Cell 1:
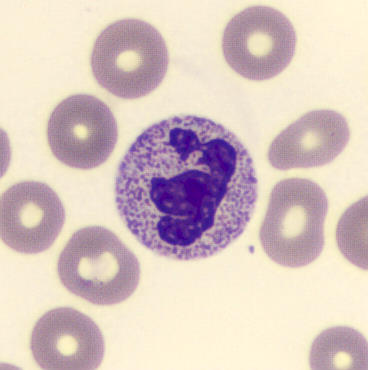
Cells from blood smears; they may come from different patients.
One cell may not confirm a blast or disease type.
Neutrophil.
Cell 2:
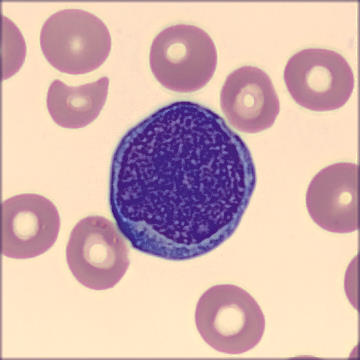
Lymphoblast.